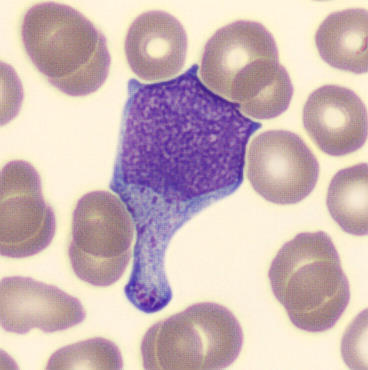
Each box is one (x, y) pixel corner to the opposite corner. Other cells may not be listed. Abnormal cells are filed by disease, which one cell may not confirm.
Microscope photo of a blood film.
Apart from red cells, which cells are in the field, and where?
Myeloblast: (79, 61) to (290, 320)